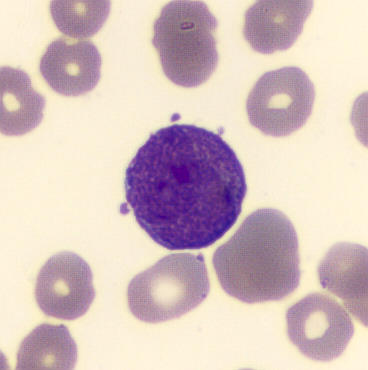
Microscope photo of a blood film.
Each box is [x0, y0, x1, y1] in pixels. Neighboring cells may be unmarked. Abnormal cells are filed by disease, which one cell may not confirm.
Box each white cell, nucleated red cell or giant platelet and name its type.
Acute promyelocytic leukemia (AML-M3) cell: [121, 121, 249, 251]